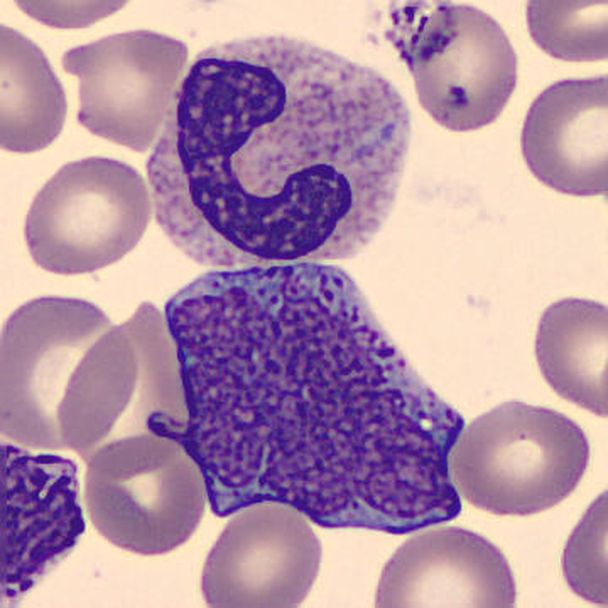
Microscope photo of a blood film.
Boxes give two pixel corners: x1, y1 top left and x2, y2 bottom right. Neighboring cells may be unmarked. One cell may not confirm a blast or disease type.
Myeloblast: x1=134 y1=272 x2=478 y2=532
Neutrophil: x1=145 y1=31 x2=410 y2=269